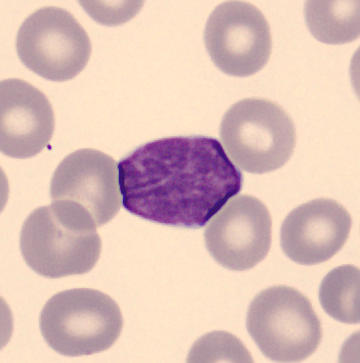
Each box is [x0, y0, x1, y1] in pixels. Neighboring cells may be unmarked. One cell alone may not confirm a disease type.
Blood smear, cell morphology.
Follicular lymphoma cell: [117, 131, 241, 230]